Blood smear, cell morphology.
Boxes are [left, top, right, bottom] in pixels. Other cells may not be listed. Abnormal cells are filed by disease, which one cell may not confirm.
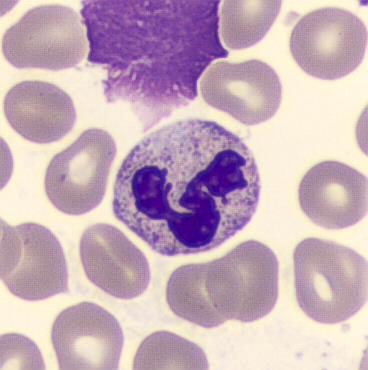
Neutrophil: [110, 116, 263, 260]